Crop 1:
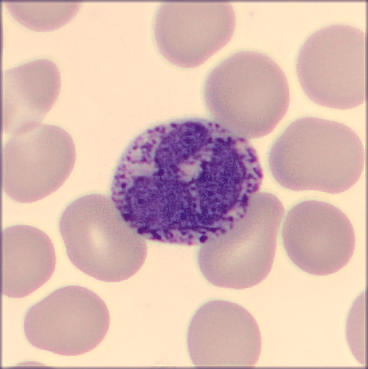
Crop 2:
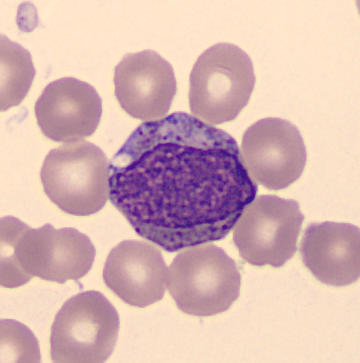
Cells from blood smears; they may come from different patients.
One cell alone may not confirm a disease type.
Crop 1: basophil
Crop 2: myelocyte